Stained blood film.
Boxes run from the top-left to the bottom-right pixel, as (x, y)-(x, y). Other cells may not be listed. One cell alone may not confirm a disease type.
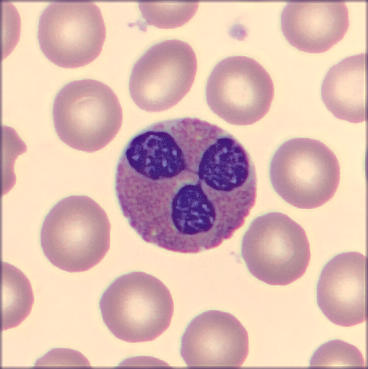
(113, 115)-(258, 257): eosinophil